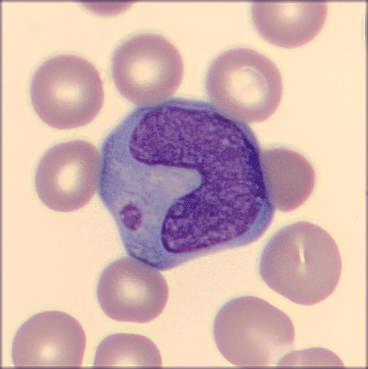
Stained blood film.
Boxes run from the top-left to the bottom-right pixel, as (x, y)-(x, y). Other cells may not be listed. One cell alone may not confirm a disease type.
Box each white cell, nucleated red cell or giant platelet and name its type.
Hyperbasophilic/activated lymphocyte: (95, 95)-(274, 271)